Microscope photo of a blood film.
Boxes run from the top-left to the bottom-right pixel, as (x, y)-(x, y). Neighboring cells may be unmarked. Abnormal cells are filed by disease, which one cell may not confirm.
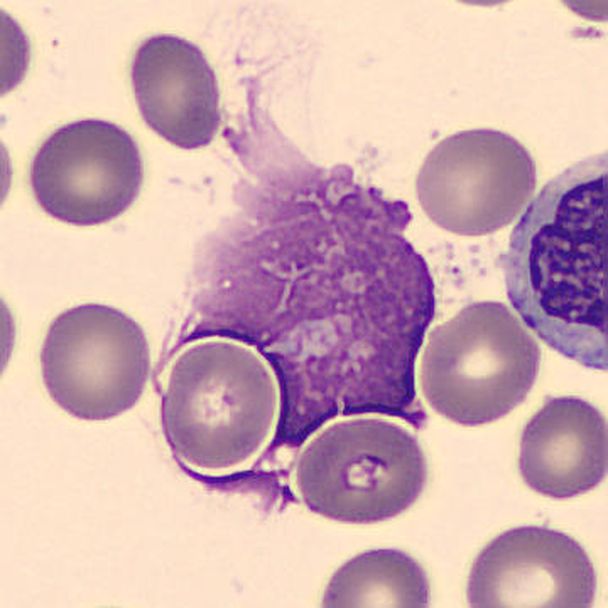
(200, 164)-(475, 511): lysed cell